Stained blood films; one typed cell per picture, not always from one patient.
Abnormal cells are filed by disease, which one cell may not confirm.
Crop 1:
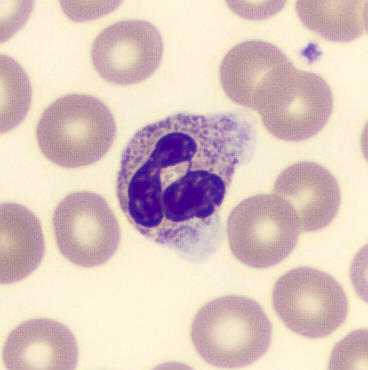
Neutrophil.
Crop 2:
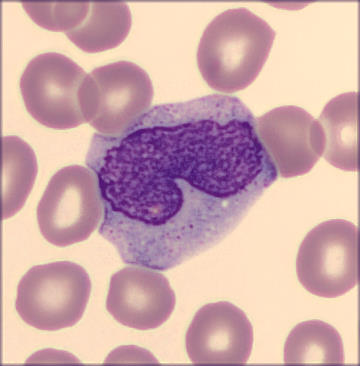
Monocyte.
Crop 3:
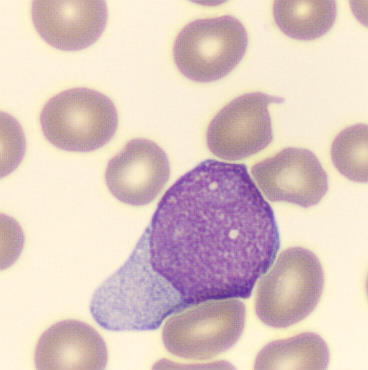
Undifferentiated blast.
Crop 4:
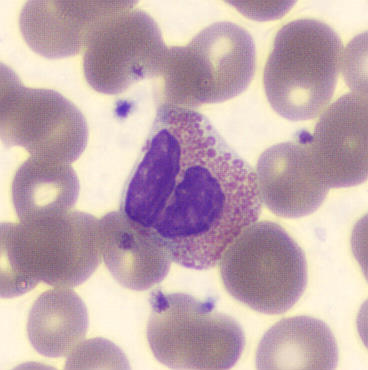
Eosinophil.
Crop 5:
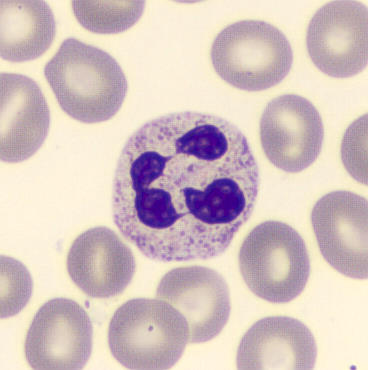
Neutrophil.
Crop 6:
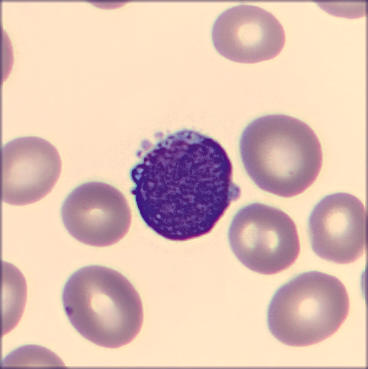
Lymphoblast.